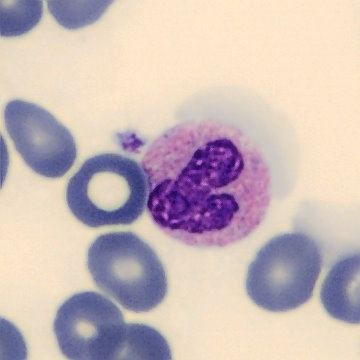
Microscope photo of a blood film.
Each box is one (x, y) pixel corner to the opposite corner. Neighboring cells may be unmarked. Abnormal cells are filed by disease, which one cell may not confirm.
(142, 116) to (272, 250): neutrophil